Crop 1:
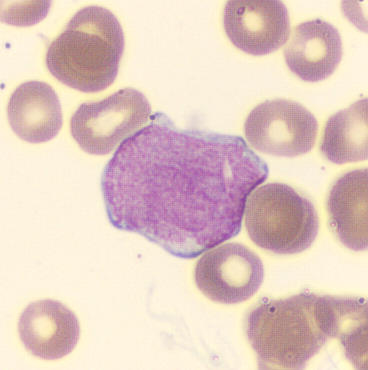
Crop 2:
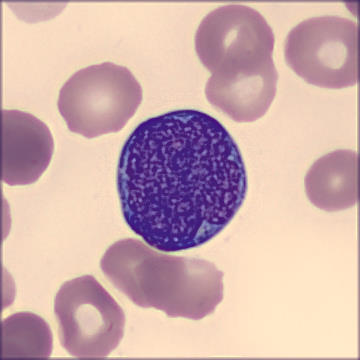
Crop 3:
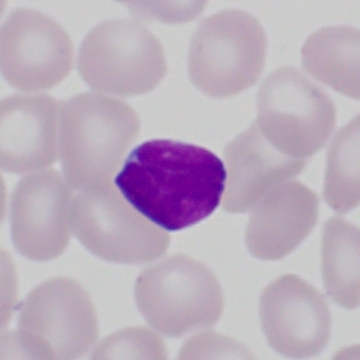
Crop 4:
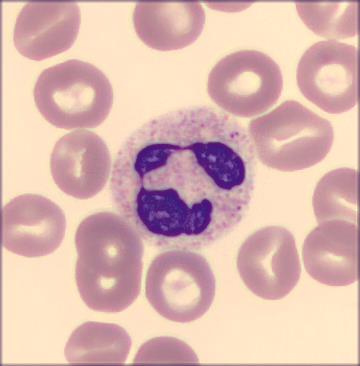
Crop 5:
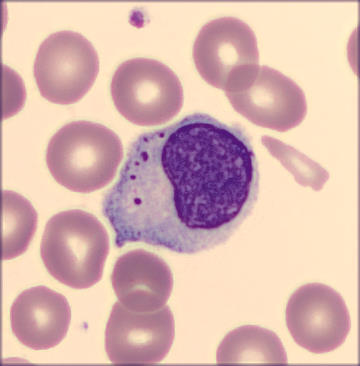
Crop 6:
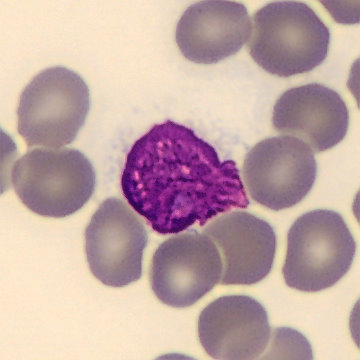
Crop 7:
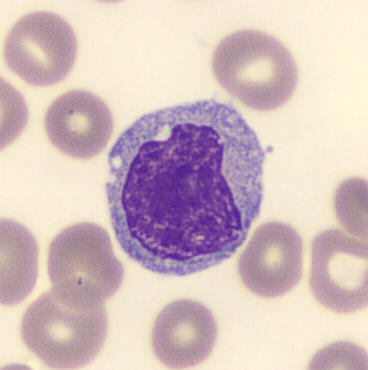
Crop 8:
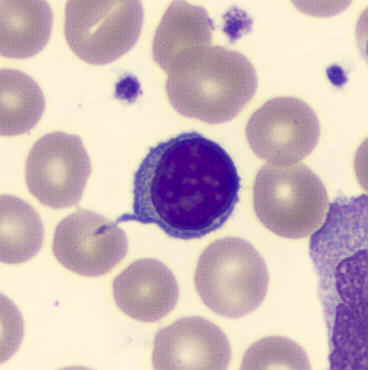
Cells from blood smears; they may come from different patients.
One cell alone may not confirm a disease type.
Crop 1: acute promyelocytic leukemia (AML-M3) cell
Crop 2: undifferentiated blast
Crop 3: follicular lymphoma cell
Crop 4: neutrophil
Crop 5: large granular lymphocyte
Crop 6: lysed cell
Crop 7: monocyte
Crop 8: lymphocyte